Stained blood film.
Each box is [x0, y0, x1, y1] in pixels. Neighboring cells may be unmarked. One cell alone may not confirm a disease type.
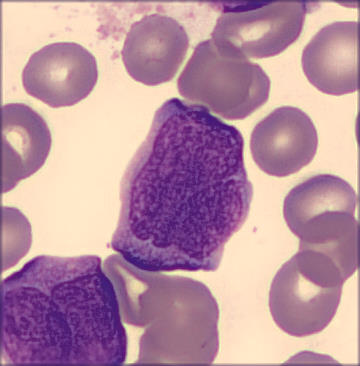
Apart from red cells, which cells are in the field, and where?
Acute promyelocytic leukemia (AML-M3) cell: [0, 241, 120, 352]
Acute promyelocytic leukemia (AML-M3) cell: [111, 98, 253, 274]